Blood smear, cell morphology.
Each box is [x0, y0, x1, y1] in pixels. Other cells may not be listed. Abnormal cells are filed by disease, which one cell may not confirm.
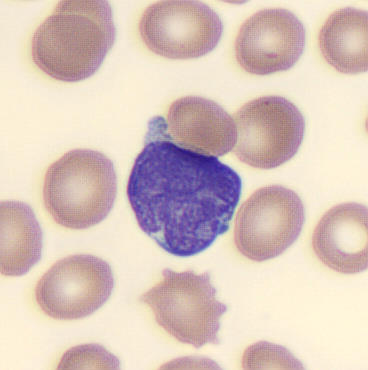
Lymphoblast: [123, 117, 245, 264]